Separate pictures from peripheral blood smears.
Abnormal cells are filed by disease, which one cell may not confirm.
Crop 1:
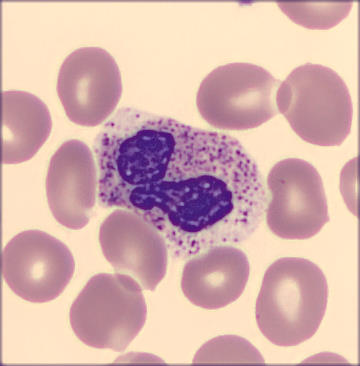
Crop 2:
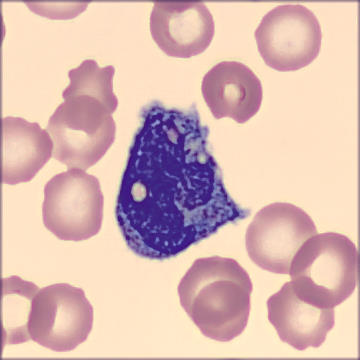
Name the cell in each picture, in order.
Crop 1: neutrophil
Crop 2: monocyte